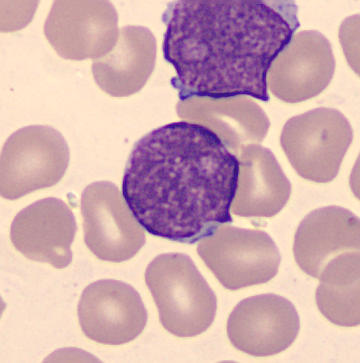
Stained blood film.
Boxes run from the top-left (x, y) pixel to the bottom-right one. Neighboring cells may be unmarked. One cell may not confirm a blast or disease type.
Mantle cell lymphoma cell: (121, 120) to (239, 244)
Mantle cell lymphoma cell: (160, 0) to (296, 111)